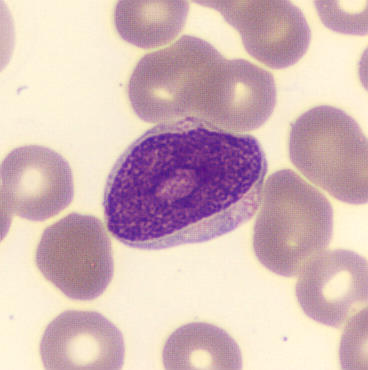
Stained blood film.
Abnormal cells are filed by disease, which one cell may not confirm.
Myeloblast.